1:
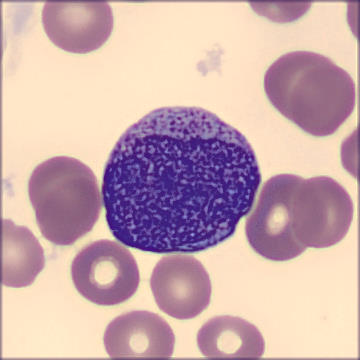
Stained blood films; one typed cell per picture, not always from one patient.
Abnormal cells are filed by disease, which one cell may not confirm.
Acute promyelocytic leukemia (AML-M3) cell.
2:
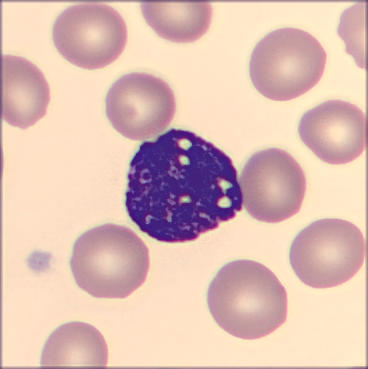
Basophil.
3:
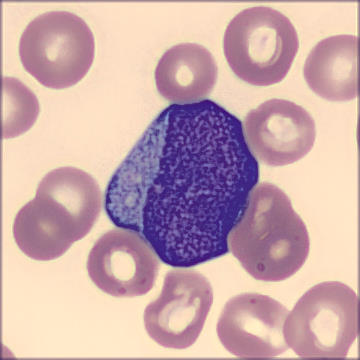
Myeloblast.
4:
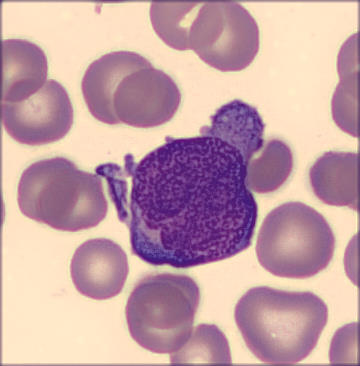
Acute promyelocytic leukemia (AML-M3) cell.